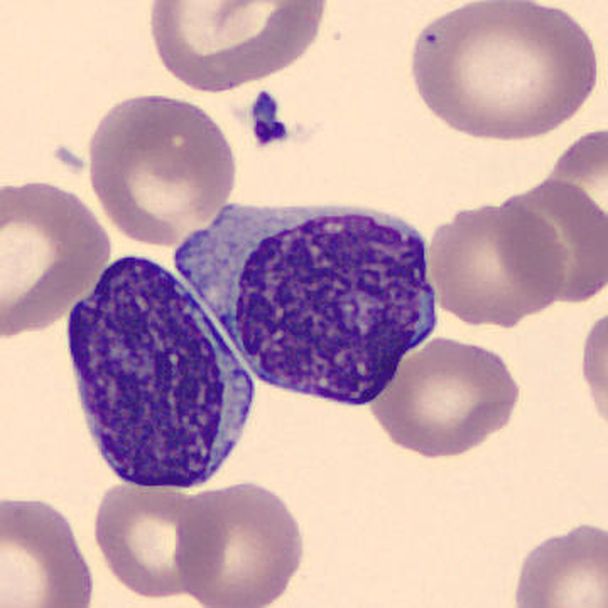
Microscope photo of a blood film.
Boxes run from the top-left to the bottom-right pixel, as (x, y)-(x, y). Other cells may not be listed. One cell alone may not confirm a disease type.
Myeloblast: (66, 256)-(255, 489)
Myeloblast: (176, 201)-(436, 406)